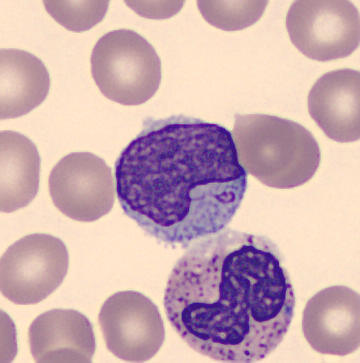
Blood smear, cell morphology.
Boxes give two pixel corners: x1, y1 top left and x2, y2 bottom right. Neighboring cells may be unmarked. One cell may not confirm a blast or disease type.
Hyperbasophilic/activated lymphocyte: x1=112 y1=112 x2=248 y2=248